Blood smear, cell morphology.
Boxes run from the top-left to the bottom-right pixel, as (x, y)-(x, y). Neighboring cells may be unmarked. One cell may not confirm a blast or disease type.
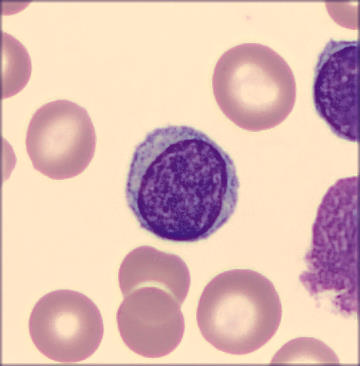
3 cells are marked: chronic lymphocytic leukemia cell (2) and lysed cell (1).
Chronic lymphocytic leukemia cell: (124, 122)-(240, 243)
Lysed cell: (298, 172)-(360, 328)
Chronic lymphocytic leukemia cell: (302, 36)-(360, 135)